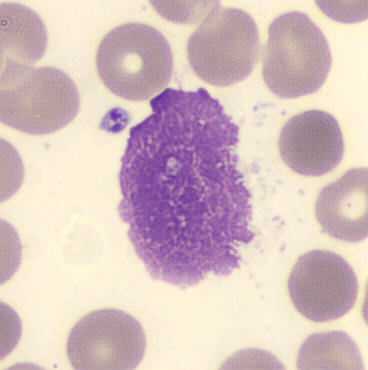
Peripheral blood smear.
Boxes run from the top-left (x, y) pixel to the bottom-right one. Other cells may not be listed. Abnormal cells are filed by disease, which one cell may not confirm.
(115, 86) to (255, 289): lysed cell